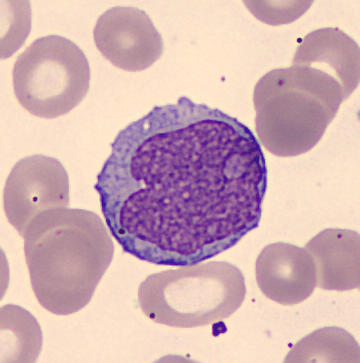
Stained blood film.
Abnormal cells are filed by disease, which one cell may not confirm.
This is a mantle cell lymphoma cell.